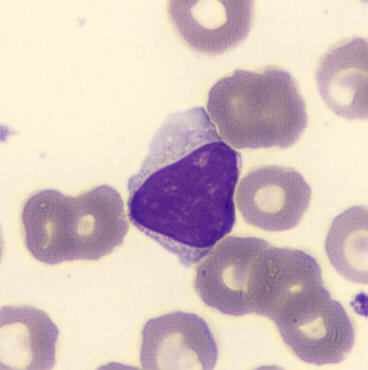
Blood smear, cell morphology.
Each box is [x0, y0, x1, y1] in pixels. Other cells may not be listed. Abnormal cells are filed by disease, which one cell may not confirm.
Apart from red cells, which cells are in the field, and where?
Lymphocyte: [125, 109, 243, 265]